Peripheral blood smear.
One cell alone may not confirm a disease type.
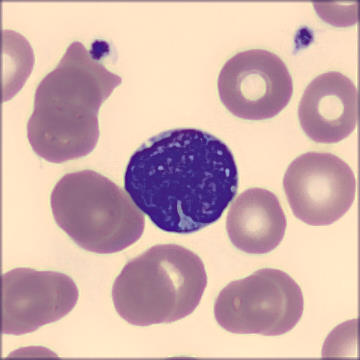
Cell type: undifferentiated blast.